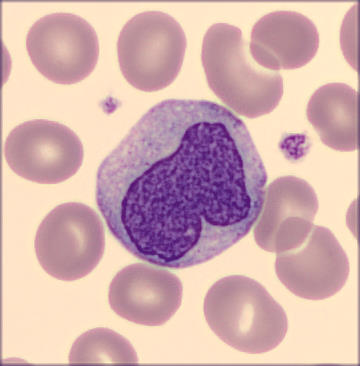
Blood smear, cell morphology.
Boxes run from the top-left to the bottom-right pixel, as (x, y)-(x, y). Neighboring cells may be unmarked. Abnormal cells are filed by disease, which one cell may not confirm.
(93, 98)-(269, 271): monocyte